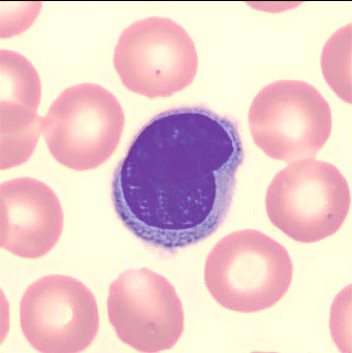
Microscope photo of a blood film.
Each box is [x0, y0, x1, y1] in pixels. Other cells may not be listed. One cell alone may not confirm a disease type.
Sézary cell: [109, 103, 245, 256]